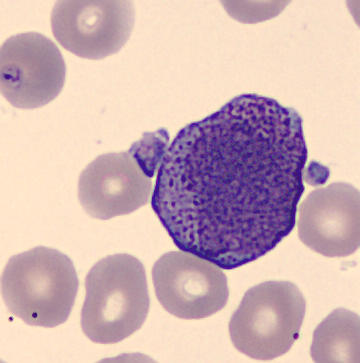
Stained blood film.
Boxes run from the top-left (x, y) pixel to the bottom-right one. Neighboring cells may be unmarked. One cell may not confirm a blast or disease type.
Acute promyelocytic leukemia (AML-M3) cell: (149, 91) to (308, 272)